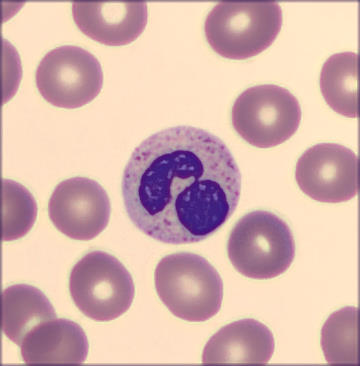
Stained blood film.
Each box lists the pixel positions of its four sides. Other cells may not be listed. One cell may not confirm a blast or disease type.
Neutrophil: left=120, top=123, right=242, bottom=246